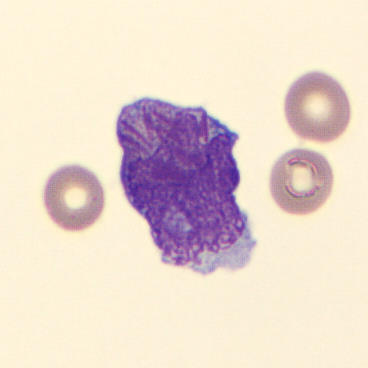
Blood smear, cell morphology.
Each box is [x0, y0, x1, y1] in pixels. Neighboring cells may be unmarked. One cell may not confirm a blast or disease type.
Acute promyelocytic leukemia (AML-M3) cell: [112, 94, 259, 278]